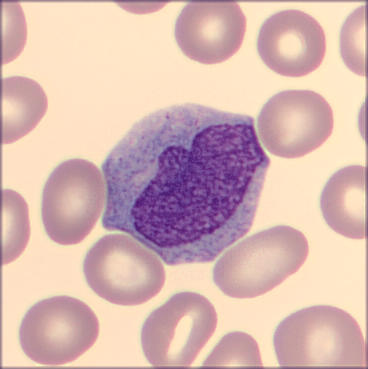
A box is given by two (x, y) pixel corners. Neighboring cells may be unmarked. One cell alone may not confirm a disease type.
Peripheral blood smear.
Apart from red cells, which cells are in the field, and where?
Monocyte: (100, 100)-(271, 266)